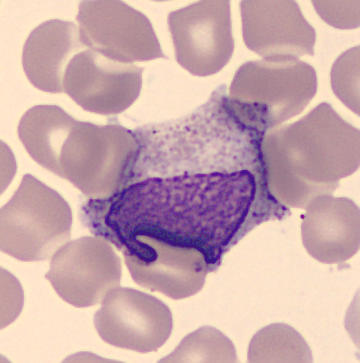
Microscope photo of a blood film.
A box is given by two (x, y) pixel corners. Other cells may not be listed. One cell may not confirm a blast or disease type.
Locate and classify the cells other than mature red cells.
Myelocyte: (82, 86)-(283, 300)